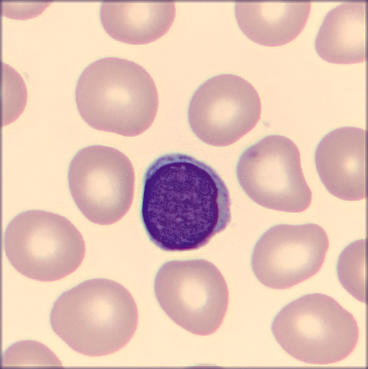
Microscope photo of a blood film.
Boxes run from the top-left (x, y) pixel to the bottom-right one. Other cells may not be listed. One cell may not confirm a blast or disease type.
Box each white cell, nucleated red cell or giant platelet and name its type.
Lymphocyte: (138, 151) to (230, 252)